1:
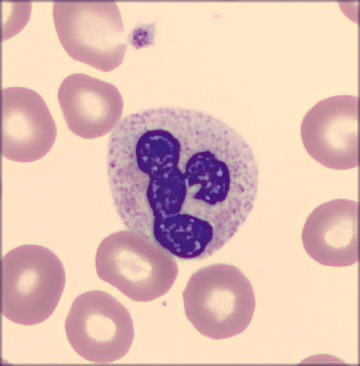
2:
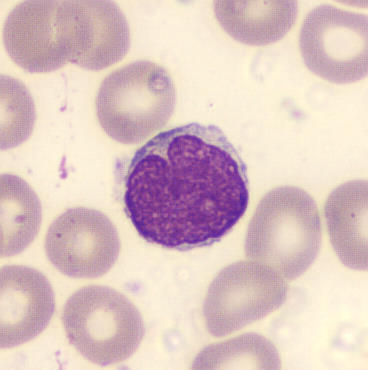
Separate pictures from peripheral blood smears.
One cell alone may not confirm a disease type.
1: neutrophil
2: mantle cell lymphoma cell